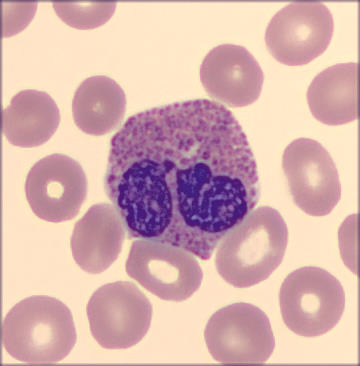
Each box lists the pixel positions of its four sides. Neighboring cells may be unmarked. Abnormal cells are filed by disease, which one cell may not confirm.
Blood smear, cell morphology.
Eosinophil: left=103, top=96, right=260, bottom=260